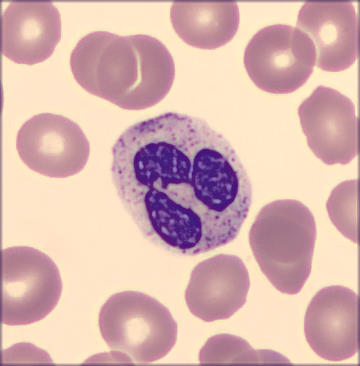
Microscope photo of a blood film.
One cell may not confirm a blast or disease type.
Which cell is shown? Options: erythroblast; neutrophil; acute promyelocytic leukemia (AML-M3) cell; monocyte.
The cell is a neutrophil.